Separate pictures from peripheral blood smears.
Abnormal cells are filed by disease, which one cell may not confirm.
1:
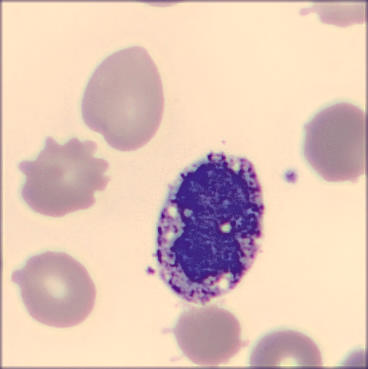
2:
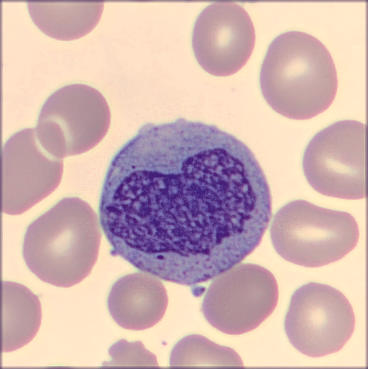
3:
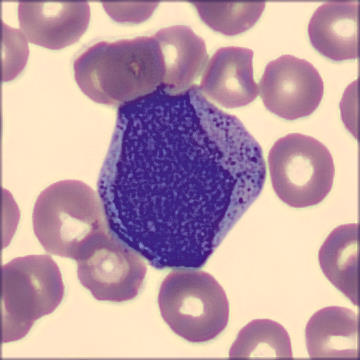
1: basophil
2: monocyte
3: acute promyelocytic leukemia (AML-M3) cell